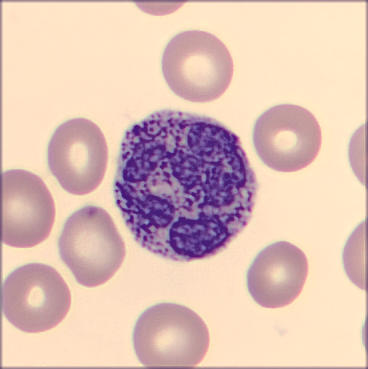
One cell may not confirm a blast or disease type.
Microscope photo of a blood film.
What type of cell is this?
The cell is a basophil.